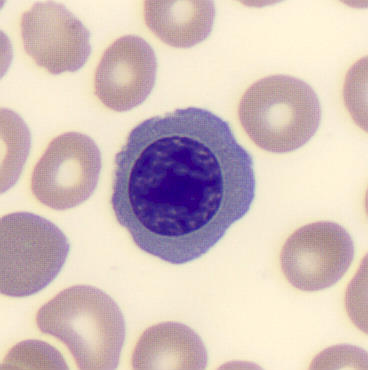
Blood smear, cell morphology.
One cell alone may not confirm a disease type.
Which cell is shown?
Erythroblast.